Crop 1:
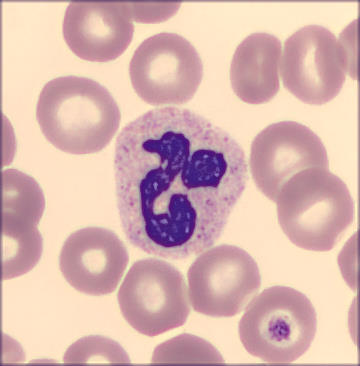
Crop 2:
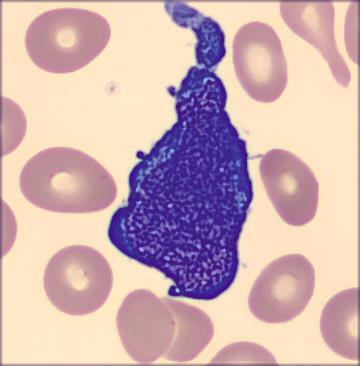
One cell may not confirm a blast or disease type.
Stained blood films; one typed cell per picture, not always from one patient.
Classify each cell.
Crop 1: neutrophil
Crop 2: undifferentiated blast